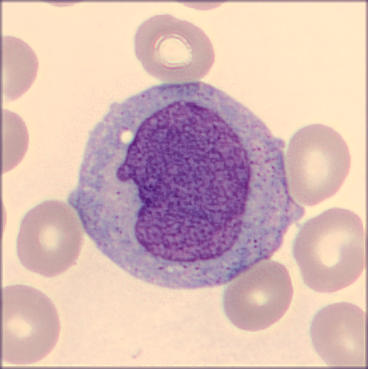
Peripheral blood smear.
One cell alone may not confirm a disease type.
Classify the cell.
Monoblast.